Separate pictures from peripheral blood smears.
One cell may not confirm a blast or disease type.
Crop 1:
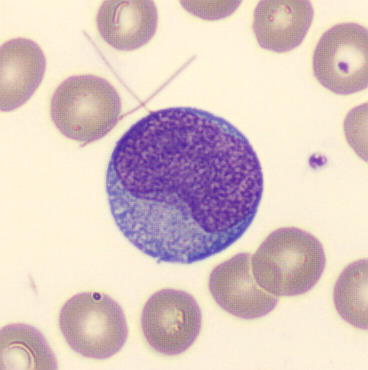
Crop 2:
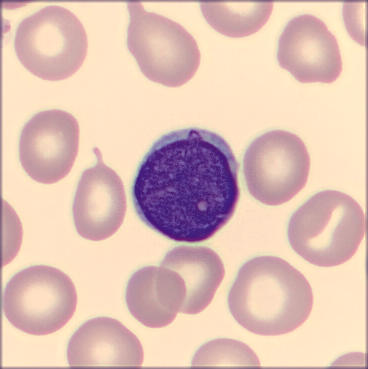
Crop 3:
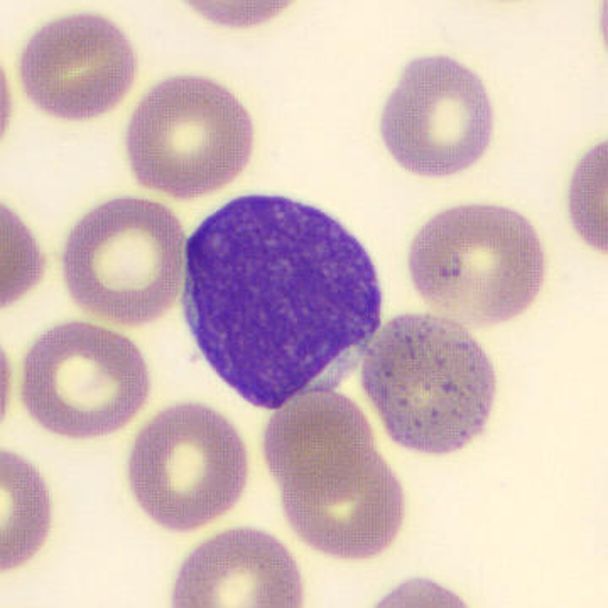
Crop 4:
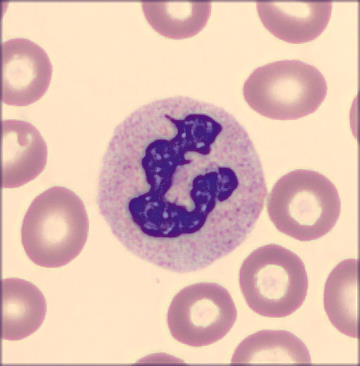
Crop 1: monoblast
Crop 2: lymphocyte
Crop 3: myeloblast
Crop 4: neutrophil